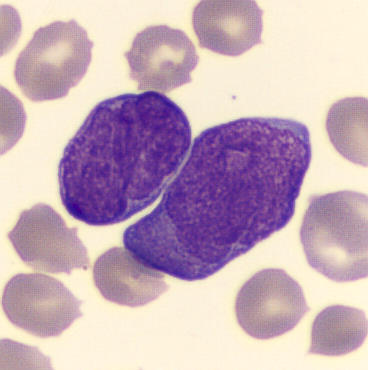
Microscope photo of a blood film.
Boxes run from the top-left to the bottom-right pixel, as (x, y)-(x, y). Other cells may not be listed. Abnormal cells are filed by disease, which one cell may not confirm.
Acute promyelocytic leukemia (AML-M3) cell: (55, 89)-(191, 226)
Acute promyelocytic leukemia (AML-M3) cell: (125, 115)-(310, 281)